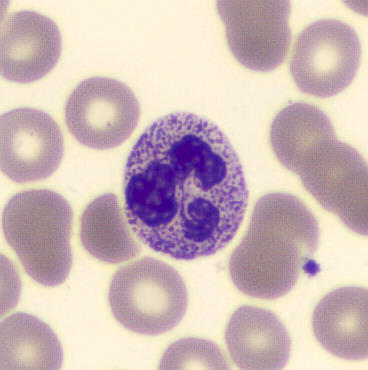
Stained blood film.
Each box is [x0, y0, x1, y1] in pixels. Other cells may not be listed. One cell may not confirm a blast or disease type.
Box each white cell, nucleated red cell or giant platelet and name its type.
Neutrophil: [121, 107, 252, 261]